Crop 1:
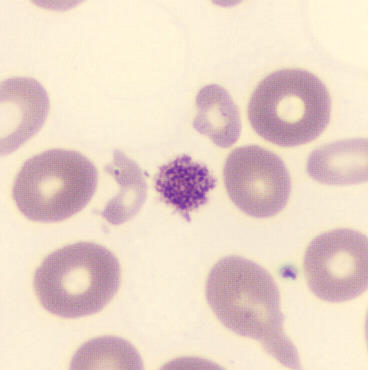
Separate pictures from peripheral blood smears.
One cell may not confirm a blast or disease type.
Giant platelet.
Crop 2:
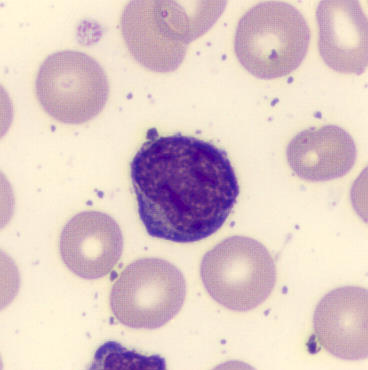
Lymphoblast.
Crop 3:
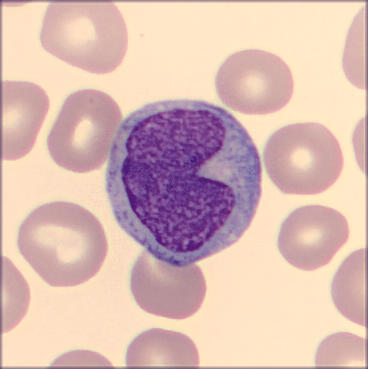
Monocyte.
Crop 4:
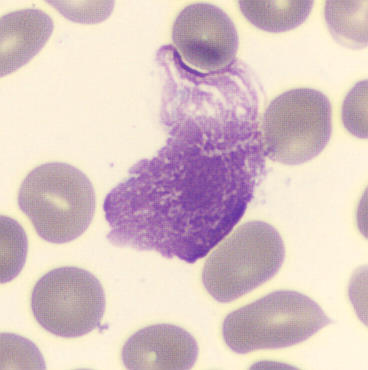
Lysed cell.
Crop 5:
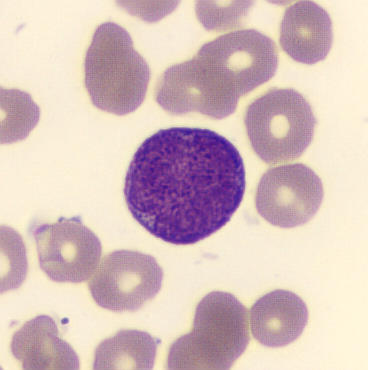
Acute promyelocytic leukemia (AML-M3) cell.
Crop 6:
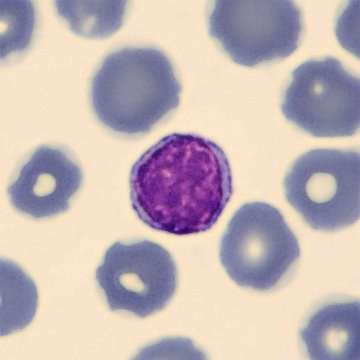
Chronic lymphocytic leukemia cell.